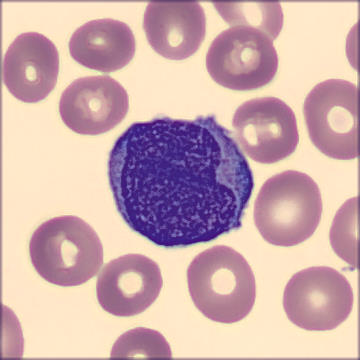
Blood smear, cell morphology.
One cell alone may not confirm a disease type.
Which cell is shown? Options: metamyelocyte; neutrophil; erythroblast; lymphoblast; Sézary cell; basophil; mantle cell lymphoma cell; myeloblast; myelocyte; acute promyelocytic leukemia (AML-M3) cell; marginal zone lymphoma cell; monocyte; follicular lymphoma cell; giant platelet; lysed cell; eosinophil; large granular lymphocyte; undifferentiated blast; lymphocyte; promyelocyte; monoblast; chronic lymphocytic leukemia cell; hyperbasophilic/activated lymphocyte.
The cell is an acute promyelocytic leukemia (AML-M3) cell.